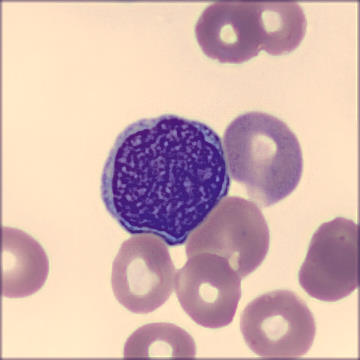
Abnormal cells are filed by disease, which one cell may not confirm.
Blood smear, cell morphology.
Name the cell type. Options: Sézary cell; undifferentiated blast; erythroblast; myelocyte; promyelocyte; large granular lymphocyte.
This is an undifferentiated blast.